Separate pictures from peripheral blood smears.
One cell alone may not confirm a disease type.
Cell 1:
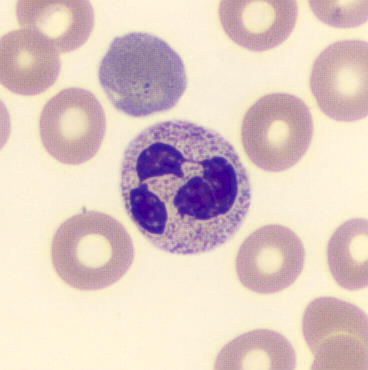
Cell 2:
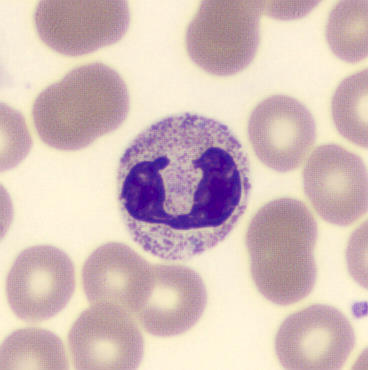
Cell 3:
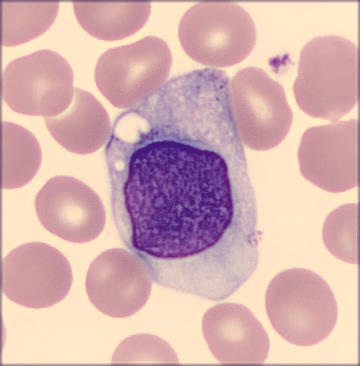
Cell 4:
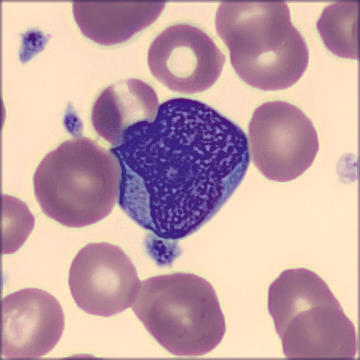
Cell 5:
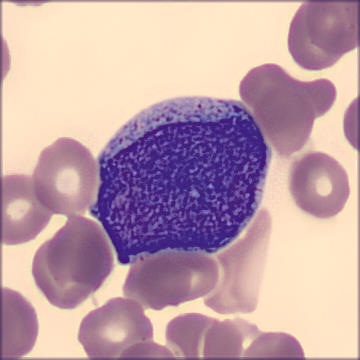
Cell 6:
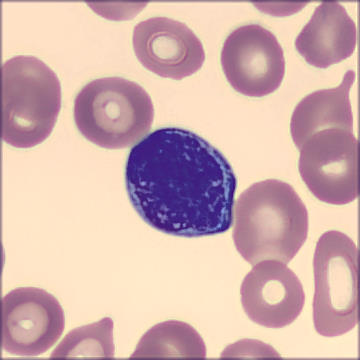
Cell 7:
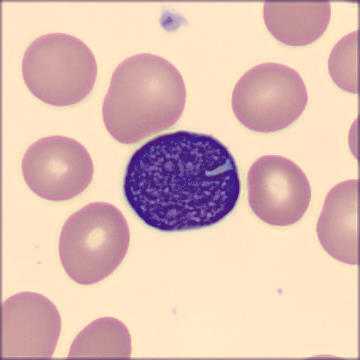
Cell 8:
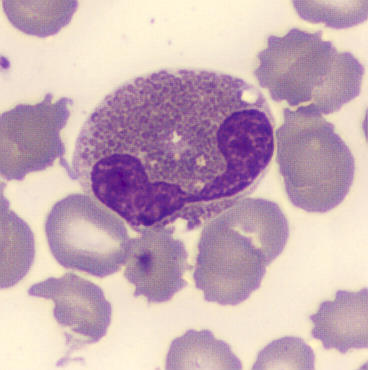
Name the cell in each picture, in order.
Cell 1: neutrophil
Cell 2: neutrophil
Cell 3: hyperbasophilic/activated lymphocyte
Cell 4: myeloblast
Cell 5: acute promyelocytic leukemia (AML-M3) cell
Cell 6: undifferentiated blast
Cell 7: undifferentiated blast
Cell 8: eosinophil